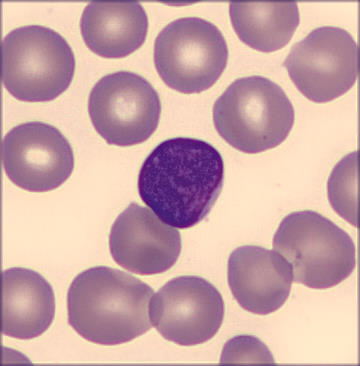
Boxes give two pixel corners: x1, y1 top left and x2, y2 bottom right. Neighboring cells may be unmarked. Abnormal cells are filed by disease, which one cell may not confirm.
Stained blood film.
Follicular lymphoma cell: x1=137 y1=134 x2=225 y2=227